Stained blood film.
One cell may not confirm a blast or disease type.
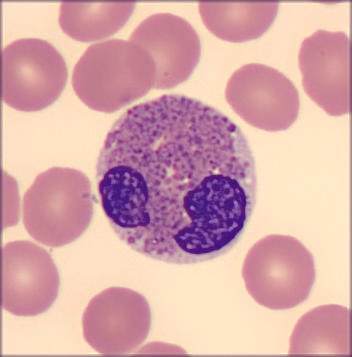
This is an eosinophil.